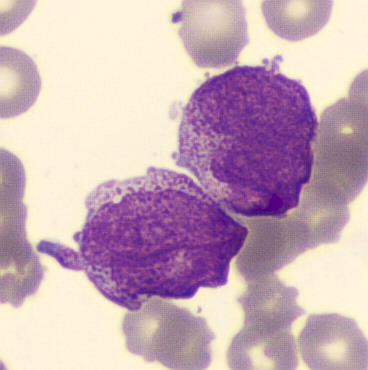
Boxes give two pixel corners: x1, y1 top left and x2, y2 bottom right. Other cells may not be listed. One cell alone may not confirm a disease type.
Blood smear, cell morphology.
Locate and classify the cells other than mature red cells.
Acute promyelocytic leukemia (AML-M3) cell: x1=73 y1=163 x2=245 y2=310
Acute promyelocytic leukemia (AML-M3) cell: x1=173 y1=61 x2=317 y2=218